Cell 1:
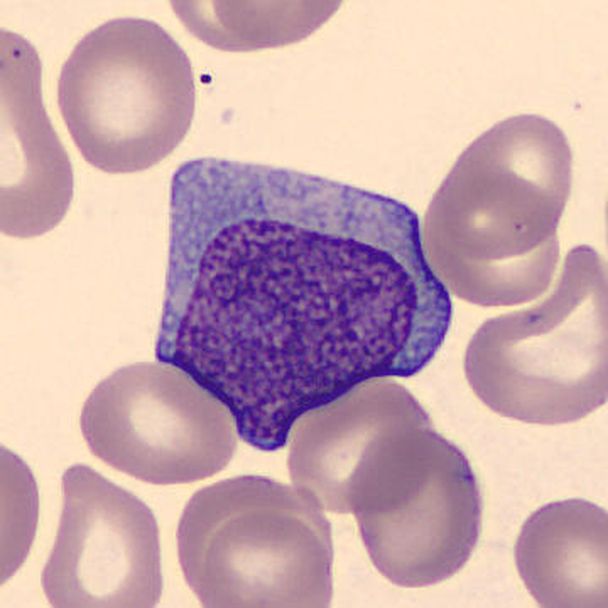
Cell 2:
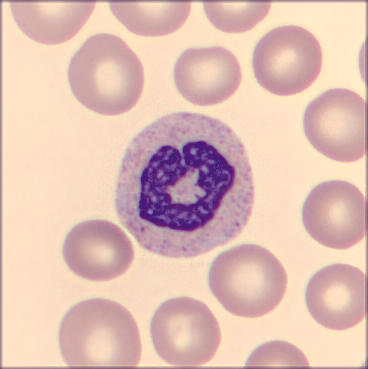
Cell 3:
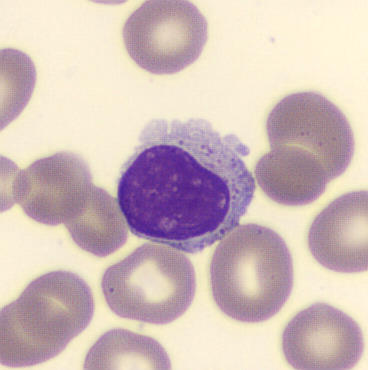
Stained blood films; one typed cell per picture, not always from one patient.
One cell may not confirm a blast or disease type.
Cell 1: myeloblast
Cell 2: neutrophil
Cell 3: large granular lymphocyte